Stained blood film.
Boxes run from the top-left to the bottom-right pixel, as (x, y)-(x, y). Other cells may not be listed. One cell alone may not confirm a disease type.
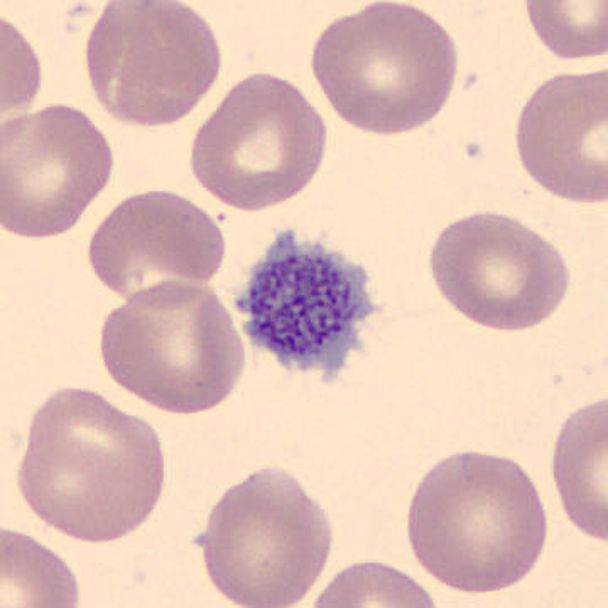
(237, 231)-(374, 378): giant platelet